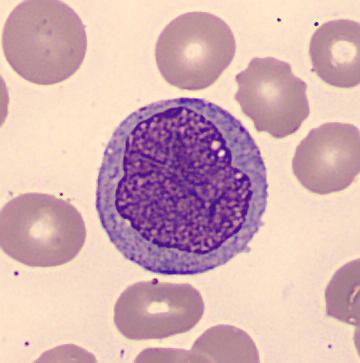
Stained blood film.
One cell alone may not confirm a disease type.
Monoblast.